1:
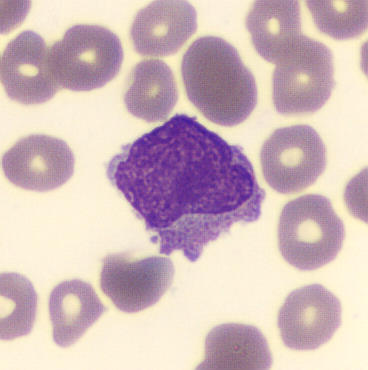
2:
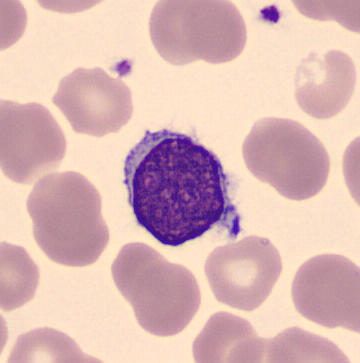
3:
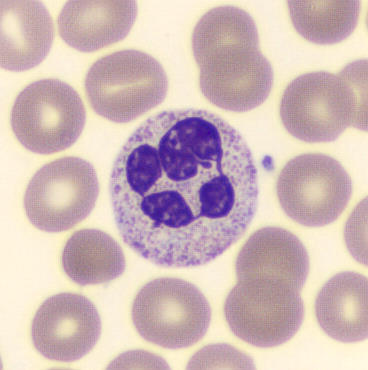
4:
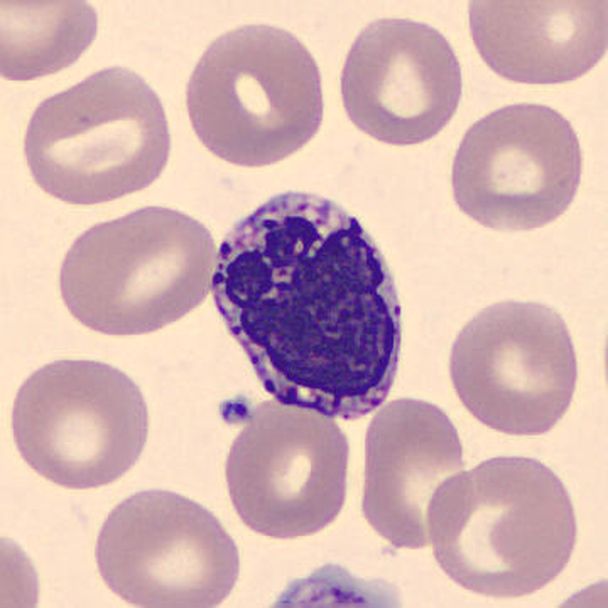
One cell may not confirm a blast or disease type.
Separate pictures from peripheral blood smears.
1: acute promyelocytic leukemia (AML-M3) cell
2: marginal zone lymphoma cell
3: neutrophil
4: basophil